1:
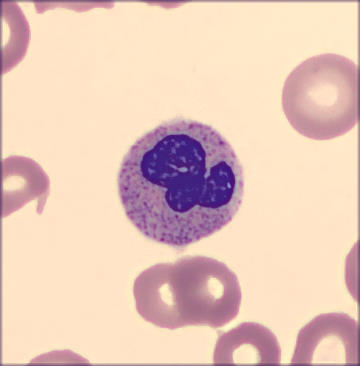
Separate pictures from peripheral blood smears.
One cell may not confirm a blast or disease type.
Neutrophil.
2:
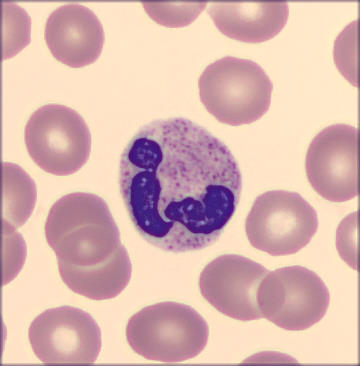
Neutrophil.
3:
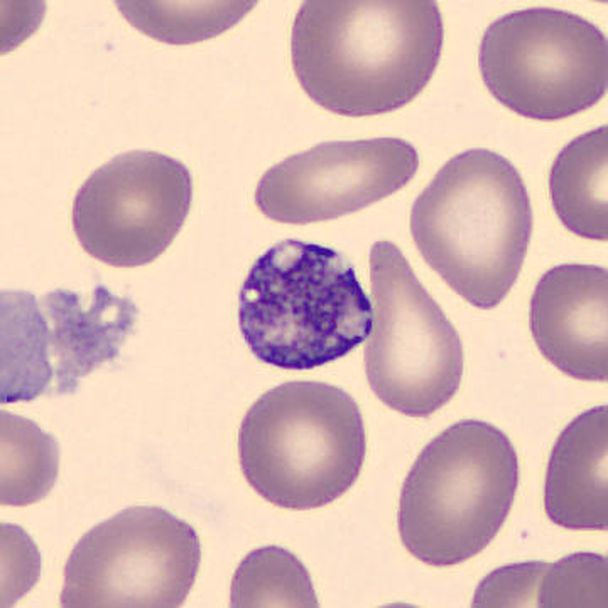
Giant platelet.
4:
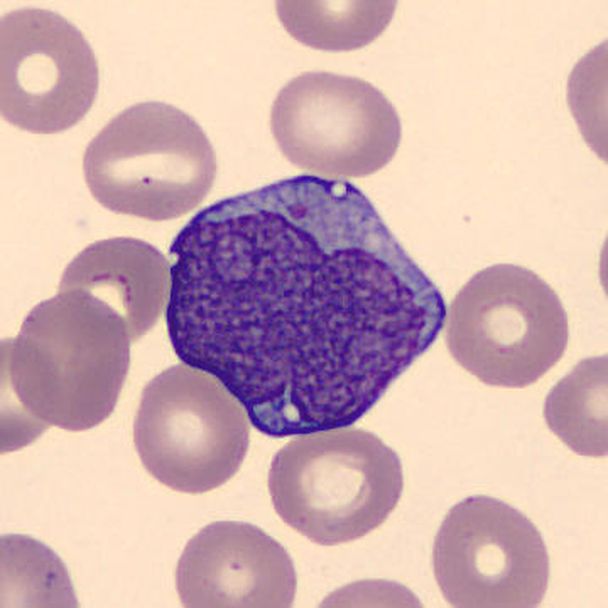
Lymphoblast.